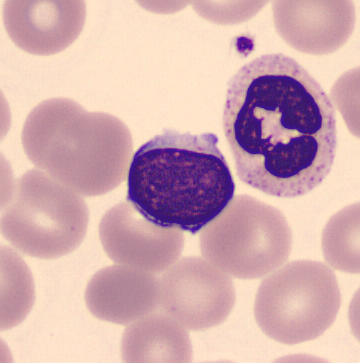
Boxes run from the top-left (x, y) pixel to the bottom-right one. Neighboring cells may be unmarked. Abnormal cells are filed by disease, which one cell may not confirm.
Stained blood film.
(126, 128) to (235, 232): chronic lymphocytic leukemia cell
(220, 51) to (338, 200): neutrophil